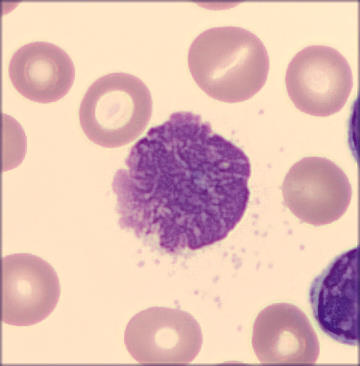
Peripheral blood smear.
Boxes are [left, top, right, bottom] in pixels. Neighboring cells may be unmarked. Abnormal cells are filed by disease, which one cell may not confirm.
Chronic lymphocytic leukemia cell: [306, 244, 359, 348]